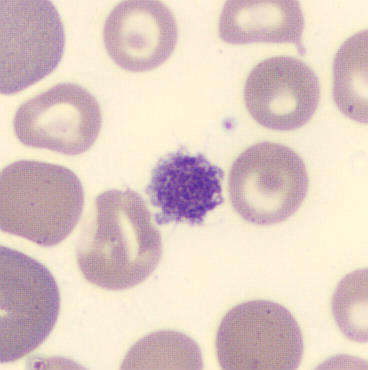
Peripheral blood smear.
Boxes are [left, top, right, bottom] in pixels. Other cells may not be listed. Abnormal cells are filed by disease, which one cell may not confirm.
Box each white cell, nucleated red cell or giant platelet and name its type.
Giant platelet: [143, 150, 227, 229]